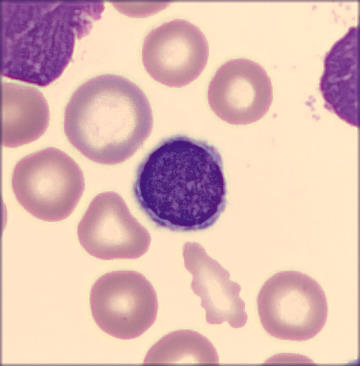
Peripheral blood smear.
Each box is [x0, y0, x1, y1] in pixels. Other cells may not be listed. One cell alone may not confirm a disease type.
Lysed cell: [0, 0, 102, 108]
Chronic lymphocytic leukemia cell: [132, 133, 228, 233]